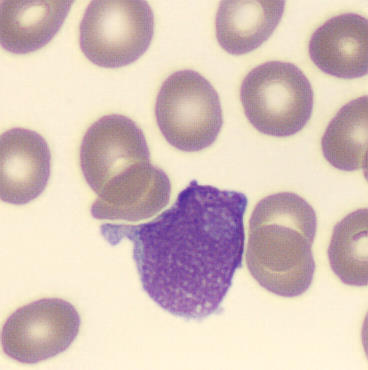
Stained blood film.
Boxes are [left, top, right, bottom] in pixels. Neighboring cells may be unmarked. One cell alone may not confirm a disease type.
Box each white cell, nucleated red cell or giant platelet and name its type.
Undifferentiated blast: [131, 177, 250, 324]